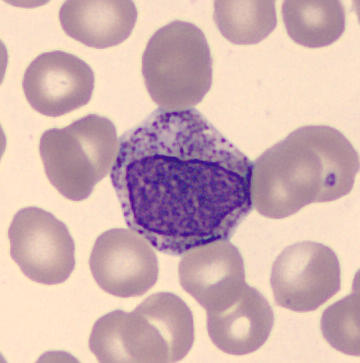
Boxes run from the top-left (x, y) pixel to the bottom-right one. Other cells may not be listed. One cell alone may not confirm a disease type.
Microscope photo of a blood film.
(110, 104) to (253, 255): myelocyte